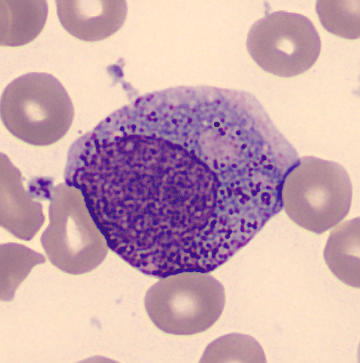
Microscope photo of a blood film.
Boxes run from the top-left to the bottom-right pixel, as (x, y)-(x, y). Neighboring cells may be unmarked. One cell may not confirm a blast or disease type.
Promyelocyte: (70, 82)-(296, 279)